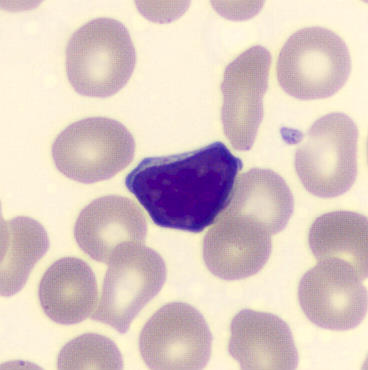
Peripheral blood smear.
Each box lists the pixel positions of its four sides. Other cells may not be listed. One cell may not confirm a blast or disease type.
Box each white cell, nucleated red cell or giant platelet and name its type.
Chronic lymphocytic leukemia cell: left=126, top=138, right=246, bottom=233